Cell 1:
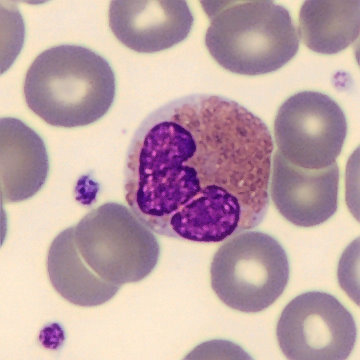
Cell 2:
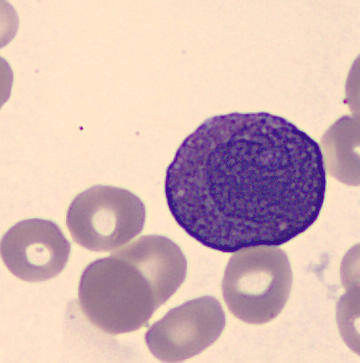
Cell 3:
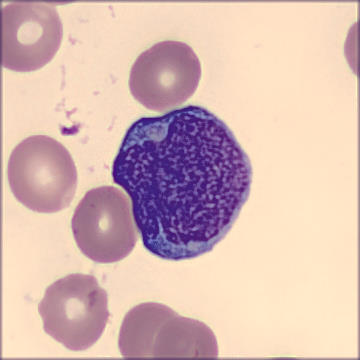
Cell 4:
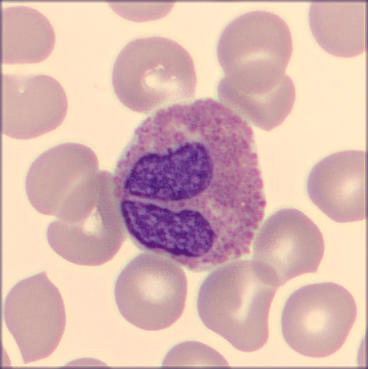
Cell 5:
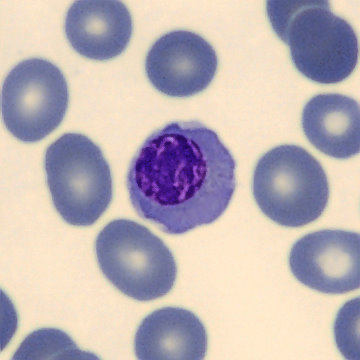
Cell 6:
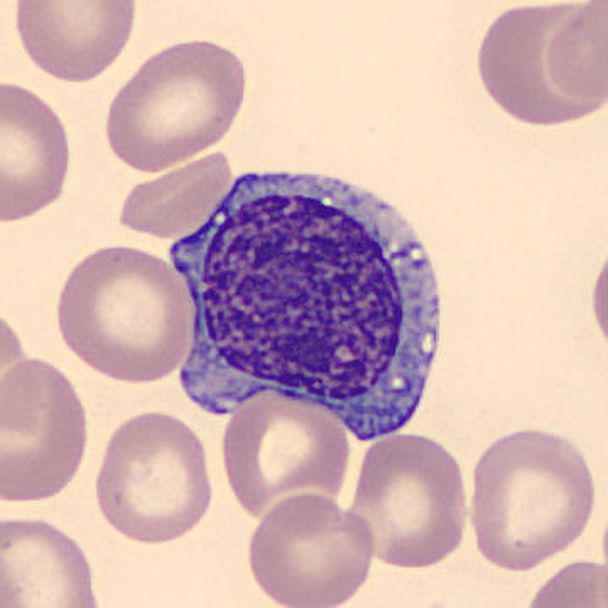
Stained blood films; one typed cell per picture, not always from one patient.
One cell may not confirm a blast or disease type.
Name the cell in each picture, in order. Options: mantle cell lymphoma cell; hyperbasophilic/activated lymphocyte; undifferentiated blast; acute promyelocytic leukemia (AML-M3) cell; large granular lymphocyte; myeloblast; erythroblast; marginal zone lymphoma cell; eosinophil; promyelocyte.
Cell 1: eosinophil
Cell 2: acute promyelocytic leukemia (AML-M3) cell
Cell 3: undifferentiated blast
Cell 4: eosinophil
Cell 5: erythroblast
Cell 6: myeloblast